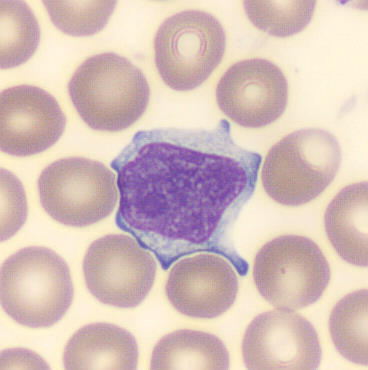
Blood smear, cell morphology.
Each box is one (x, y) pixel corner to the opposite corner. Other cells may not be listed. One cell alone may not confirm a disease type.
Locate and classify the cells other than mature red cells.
Hyperbasophilic/activated lymphocyte: (109, 119) to (262, 271)